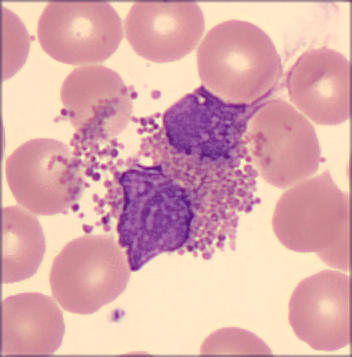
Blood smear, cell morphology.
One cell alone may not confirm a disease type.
This is an eosinophil.